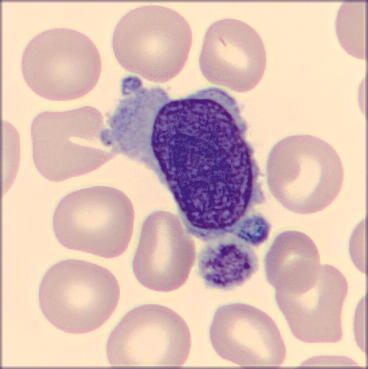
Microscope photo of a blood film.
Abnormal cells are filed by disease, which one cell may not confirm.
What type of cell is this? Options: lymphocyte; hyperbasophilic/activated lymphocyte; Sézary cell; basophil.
Sézary cell.